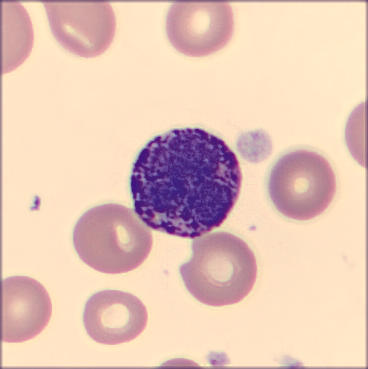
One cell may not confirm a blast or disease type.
Blood smear, cell morphology.
Basophil.